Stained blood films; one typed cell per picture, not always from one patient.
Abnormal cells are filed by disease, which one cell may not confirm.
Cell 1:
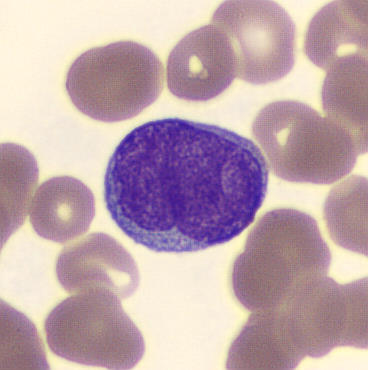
Monoblast.
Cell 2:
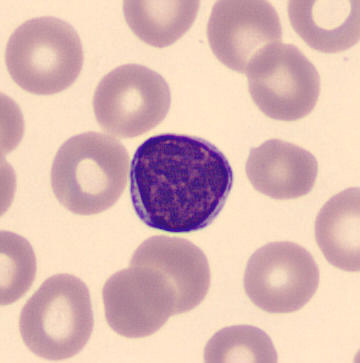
Chronic lymphocytic leukemia cell.
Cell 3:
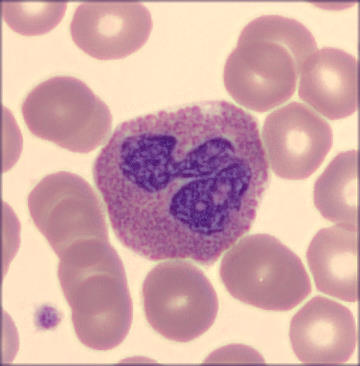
Eosinophil.
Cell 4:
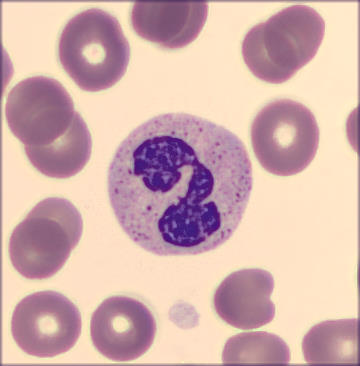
Neutrophil.